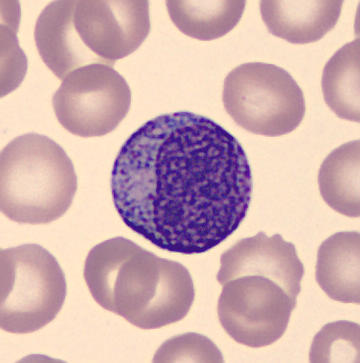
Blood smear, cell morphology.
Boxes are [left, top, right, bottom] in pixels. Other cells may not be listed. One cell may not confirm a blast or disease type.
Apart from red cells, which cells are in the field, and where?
Myelocyte: [108, 108, 254, 256]